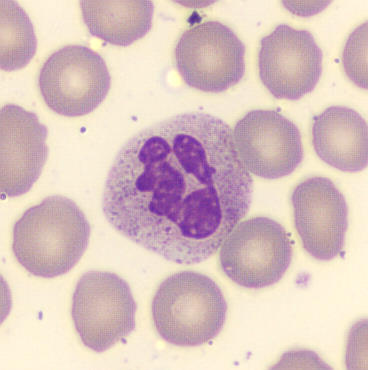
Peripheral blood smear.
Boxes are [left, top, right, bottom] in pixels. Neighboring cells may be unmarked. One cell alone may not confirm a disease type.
Neutrophil: [98, 110, 254, 268]